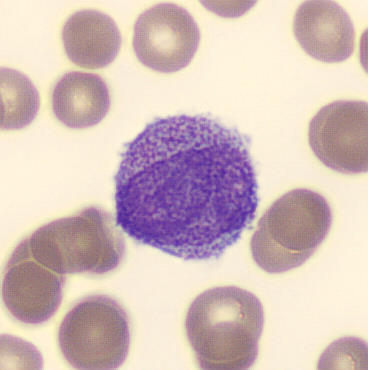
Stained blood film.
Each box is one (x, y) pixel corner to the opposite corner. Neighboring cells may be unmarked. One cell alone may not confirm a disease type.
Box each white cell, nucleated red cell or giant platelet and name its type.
Acute promyelocytic leukemia (AML-M3) cell: (110, 109) to (262, 263)